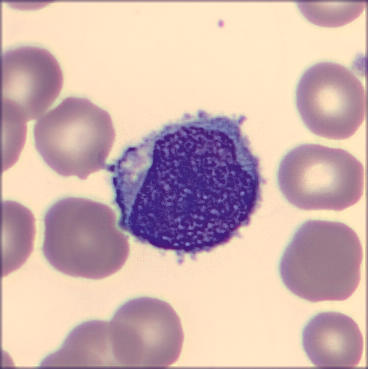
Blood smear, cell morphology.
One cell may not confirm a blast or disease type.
This is a lymphoblast.